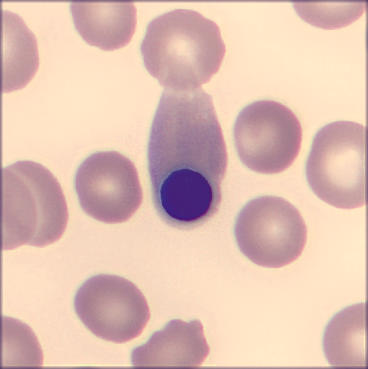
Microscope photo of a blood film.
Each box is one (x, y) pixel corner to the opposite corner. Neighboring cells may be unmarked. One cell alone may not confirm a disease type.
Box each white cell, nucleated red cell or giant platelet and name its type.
Erythroblast: (145, 84) to (227, 229)